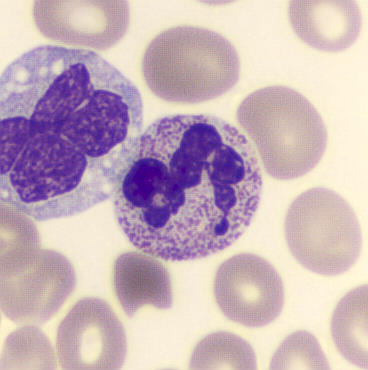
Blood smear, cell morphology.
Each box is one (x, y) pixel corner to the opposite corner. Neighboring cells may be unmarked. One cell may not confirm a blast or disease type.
Monocyte: (0, 41) to (145, 223)
Neutrophil: (109, 109) to (266, 262)